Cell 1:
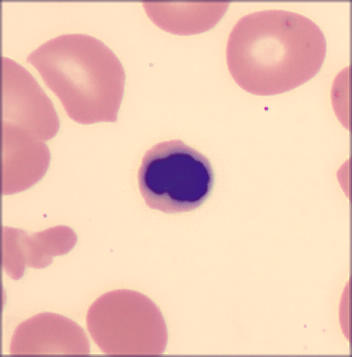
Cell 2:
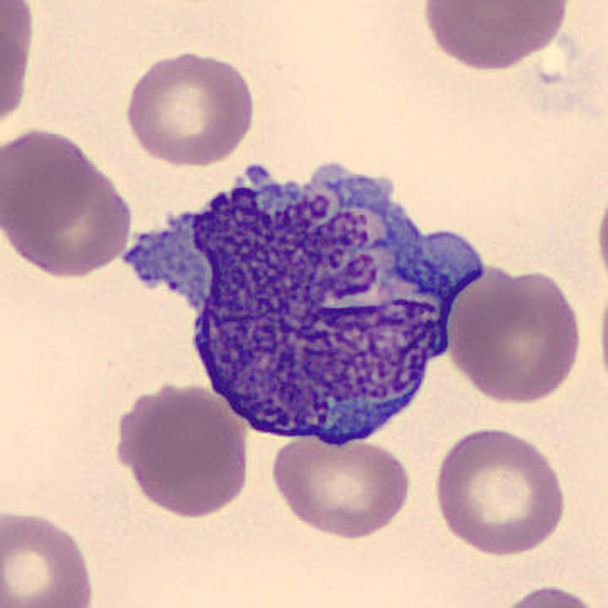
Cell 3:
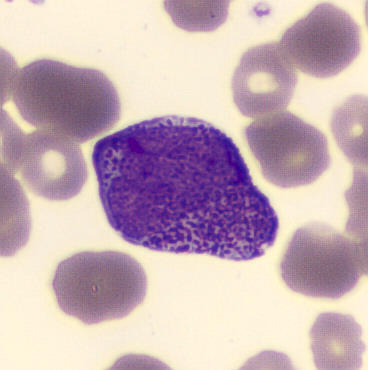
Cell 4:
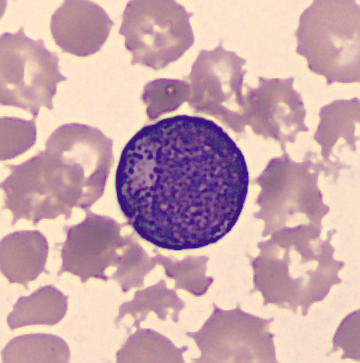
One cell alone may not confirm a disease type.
Cells from blood smears; they may come from different patients.
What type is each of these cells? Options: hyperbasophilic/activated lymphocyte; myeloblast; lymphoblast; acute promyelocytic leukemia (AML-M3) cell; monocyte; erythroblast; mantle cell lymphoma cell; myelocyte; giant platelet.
Cell 1: erythroblast
Cell 2: myeloblast
Cell 3: acute promyelocytic leukemia (AML-M3) cell or myeloblast (labeled differently on repeated readings)
Cell 4: myelocyte